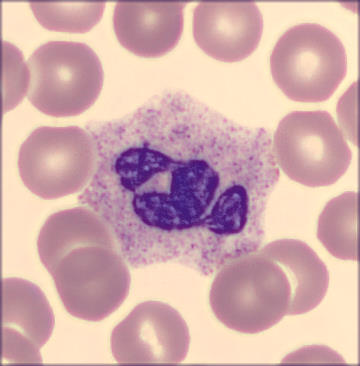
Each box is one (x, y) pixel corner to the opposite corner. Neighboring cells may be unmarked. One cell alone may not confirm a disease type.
Peripheral blood smear.
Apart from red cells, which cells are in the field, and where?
Neutrophil: (78, 88) to (275, 279)